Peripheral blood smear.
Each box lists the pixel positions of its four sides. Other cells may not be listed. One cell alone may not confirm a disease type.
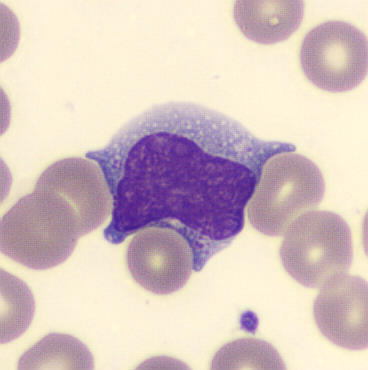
left=94, top=100, right=265, bottom=274: hyperbasophilic/activated lymphocyte